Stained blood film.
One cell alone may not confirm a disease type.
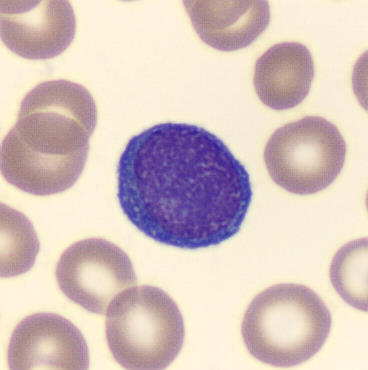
This is a hyperbasophilic/activated lymphocyte.